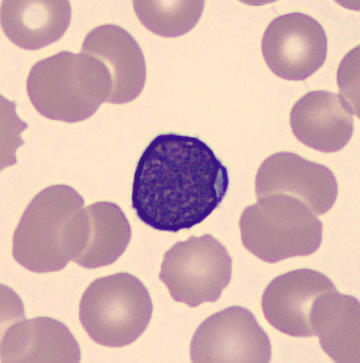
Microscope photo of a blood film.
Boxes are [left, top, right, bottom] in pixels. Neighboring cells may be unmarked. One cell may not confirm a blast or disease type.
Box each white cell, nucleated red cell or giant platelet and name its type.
Sézary cell: [129, 132, 228, 234]